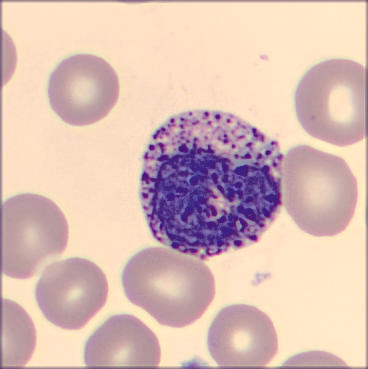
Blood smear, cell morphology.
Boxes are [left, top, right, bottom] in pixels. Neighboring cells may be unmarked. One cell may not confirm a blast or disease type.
[135, 107, 283, 260]: basophil